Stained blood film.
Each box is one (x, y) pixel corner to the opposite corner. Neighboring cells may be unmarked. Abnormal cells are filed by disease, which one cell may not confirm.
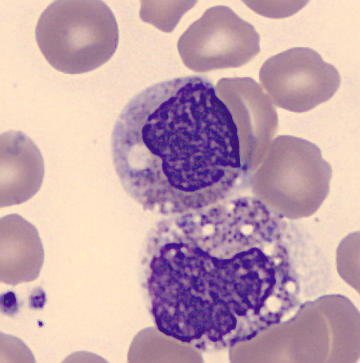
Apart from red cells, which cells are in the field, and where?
Myelocyte: (109, 76) to (250, 217)
Metamyelocyte: (140, 222) to (284, 343)